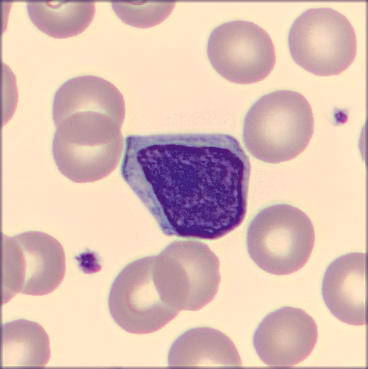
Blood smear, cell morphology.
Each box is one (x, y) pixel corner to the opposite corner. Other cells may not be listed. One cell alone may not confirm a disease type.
(122, 131) to (251, 240): chronic lymphocytic leukemia cell